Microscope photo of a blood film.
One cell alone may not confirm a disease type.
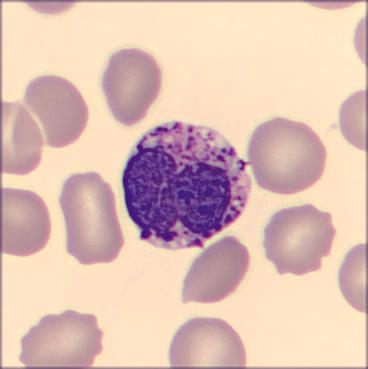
Basophil.